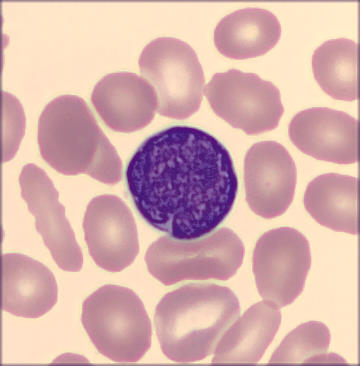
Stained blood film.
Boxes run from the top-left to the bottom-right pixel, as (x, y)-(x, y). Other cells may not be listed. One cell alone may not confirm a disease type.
Lymphoblast: (124, 123)-(239, 239)